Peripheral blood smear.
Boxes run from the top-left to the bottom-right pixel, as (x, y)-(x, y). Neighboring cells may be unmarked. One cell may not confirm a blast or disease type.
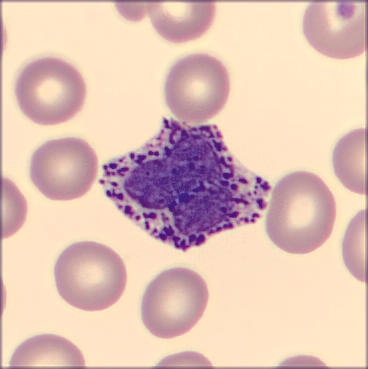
(98, 117)-(266, 252): basophil